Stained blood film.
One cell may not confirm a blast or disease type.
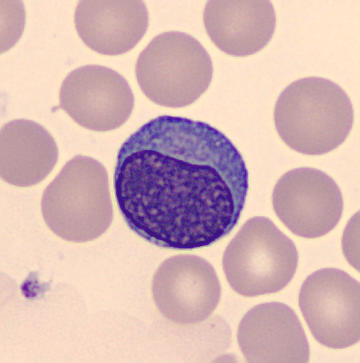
Hyperbasophilic/activated lymphocyte.